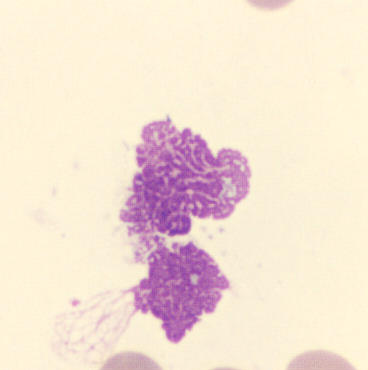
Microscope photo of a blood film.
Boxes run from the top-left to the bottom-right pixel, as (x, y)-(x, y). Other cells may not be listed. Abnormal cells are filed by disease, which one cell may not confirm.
Lysed cell: (112, 248)-(240, 330)
Lysed cell: (116, 116)-(250, 347)